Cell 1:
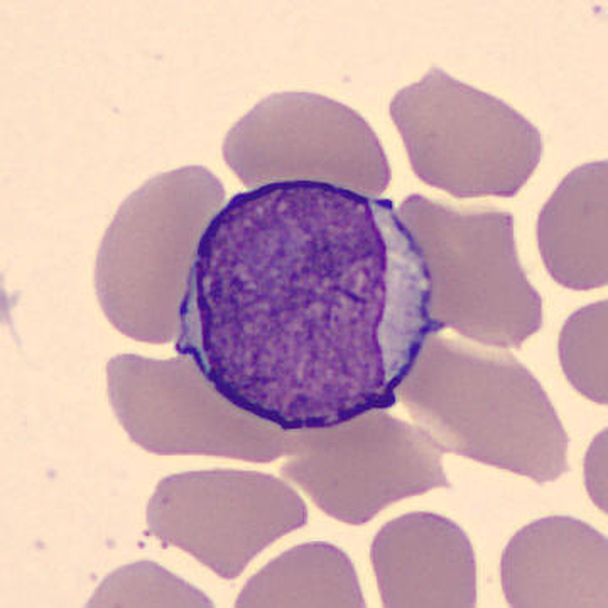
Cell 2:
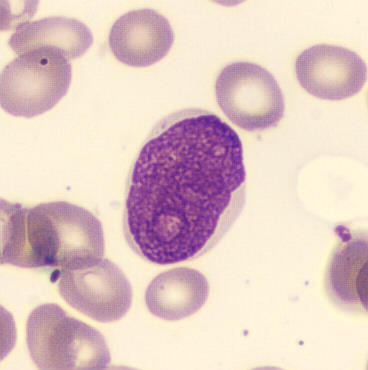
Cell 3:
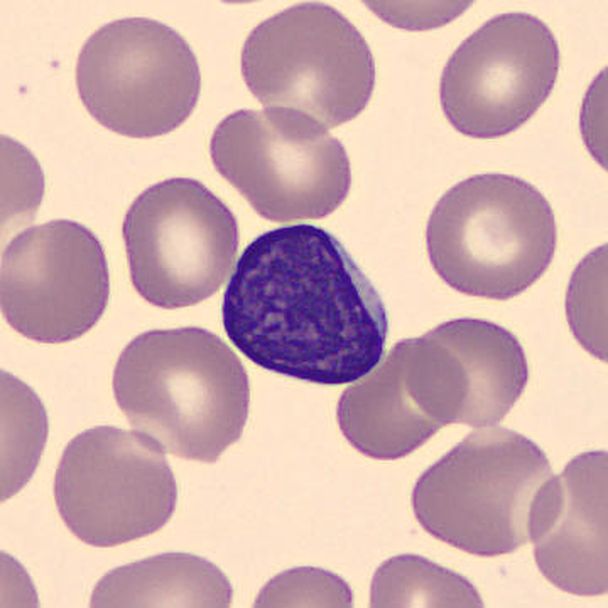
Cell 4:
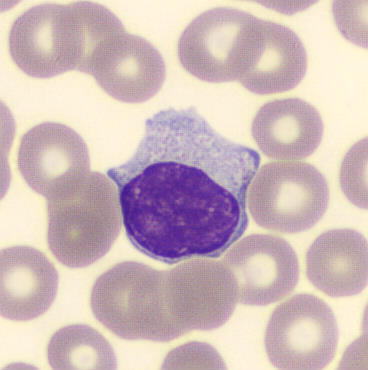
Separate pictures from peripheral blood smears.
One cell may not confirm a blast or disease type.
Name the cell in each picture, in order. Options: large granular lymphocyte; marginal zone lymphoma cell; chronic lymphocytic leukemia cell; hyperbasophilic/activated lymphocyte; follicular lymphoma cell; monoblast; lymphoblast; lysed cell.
Cell 1: lymphoblast
Cell 2: lymphoblast
Cell 3: chronic lymphocytic leukemia cell
Cell 4: hyperbasophilic/activated lymphocyte